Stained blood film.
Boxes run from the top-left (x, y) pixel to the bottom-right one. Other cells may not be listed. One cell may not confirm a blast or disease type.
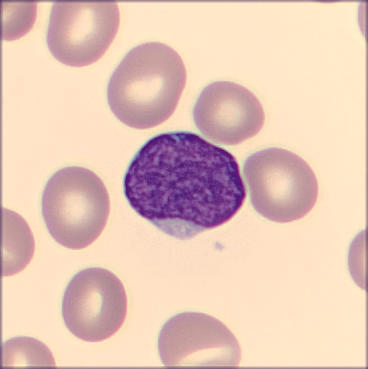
Lymphoblast: (121, 129) to (246, 240)